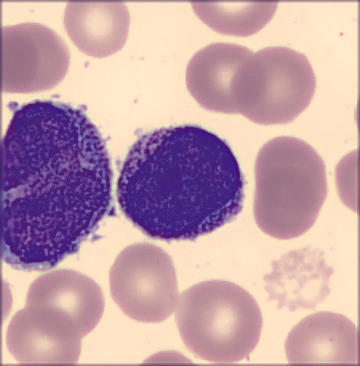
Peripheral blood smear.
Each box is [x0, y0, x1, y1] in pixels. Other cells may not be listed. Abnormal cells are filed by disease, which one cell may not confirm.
[0, 99, 114, 273]: acute promyelocytic leukemia (AML-M3) cell
[116, 122, 247, 242]: acute promyelocytic leukemia (AML-M3) cell